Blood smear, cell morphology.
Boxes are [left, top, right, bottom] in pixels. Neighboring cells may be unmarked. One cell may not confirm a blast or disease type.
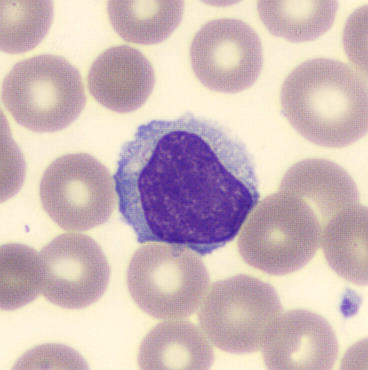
[112, 110, 260, 257]: hyperbasophilic/activated lymphocyte